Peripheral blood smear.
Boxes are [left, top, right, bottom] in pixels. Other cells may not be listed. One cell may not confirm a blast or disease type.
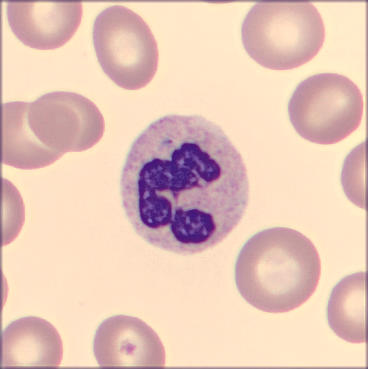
Neutrophil: [118, 91, 275, 265]